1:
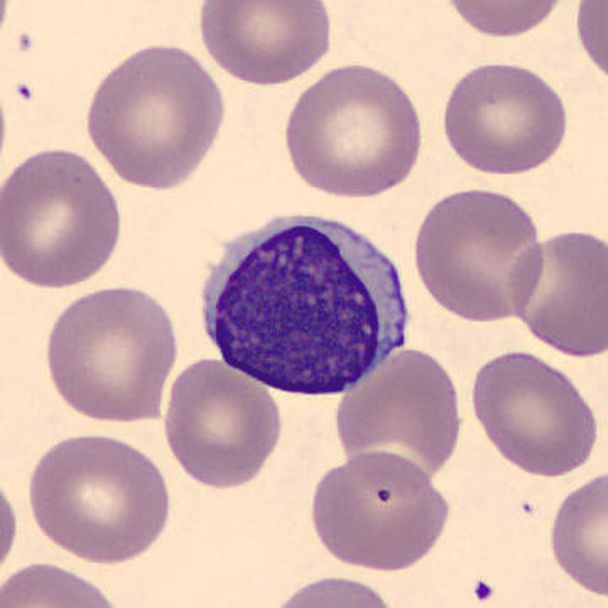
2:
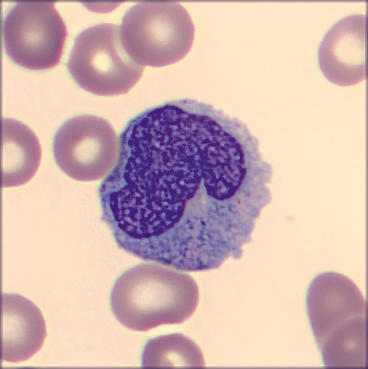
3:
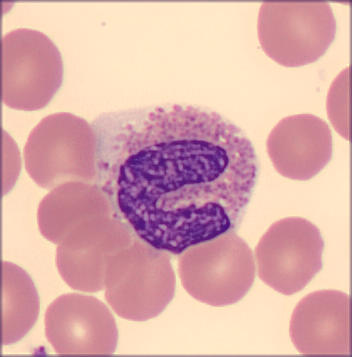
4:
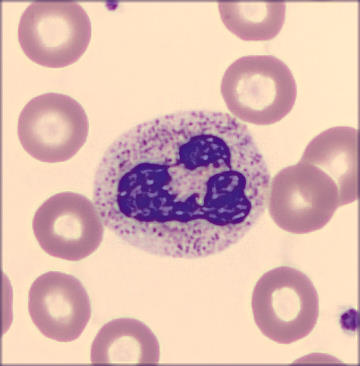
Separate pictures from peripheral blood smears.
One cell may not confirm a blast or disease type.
1: lymphocyte
2: monocyte
3: eosinophil
4: neutrophil